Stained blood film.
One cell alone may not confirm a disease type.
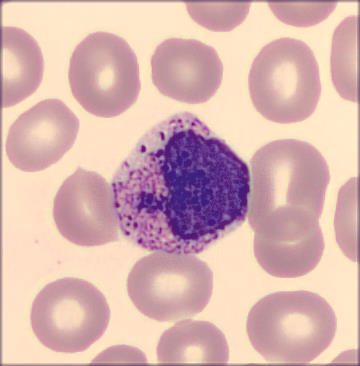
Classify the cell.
Basophil.